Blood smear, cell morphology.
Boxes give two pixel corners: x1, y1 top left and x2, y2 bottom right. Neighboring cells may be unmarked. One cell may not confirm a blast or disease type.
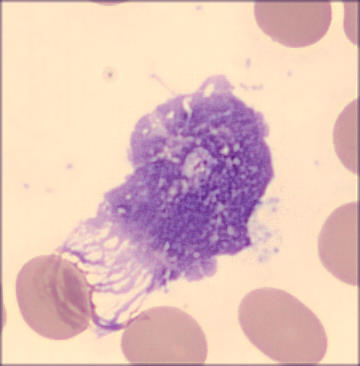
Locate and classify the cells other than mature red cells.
Lysed cell: x1=105 y1=75 x2=274 y2=289